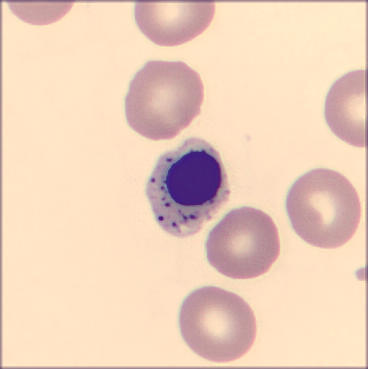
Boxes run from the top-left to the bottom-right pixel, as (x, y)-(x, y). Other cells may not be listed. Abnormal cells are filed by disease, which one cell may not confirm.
Blood smear, cell morphology.
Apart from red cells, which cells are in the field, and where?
Erythroblast: (145, 136)-(227, 238)